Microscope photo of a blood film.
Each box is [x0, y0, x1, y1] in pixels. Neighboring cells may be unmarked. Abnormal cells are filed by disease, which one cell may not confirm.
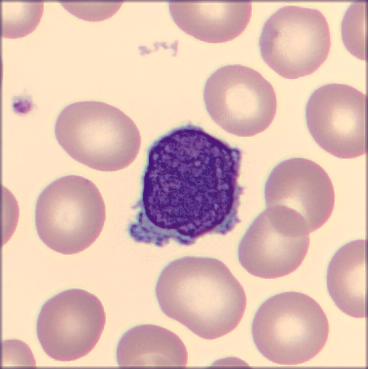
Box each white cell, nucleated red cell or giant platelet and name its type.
Sézary cell: [128, 123, 244, 247]